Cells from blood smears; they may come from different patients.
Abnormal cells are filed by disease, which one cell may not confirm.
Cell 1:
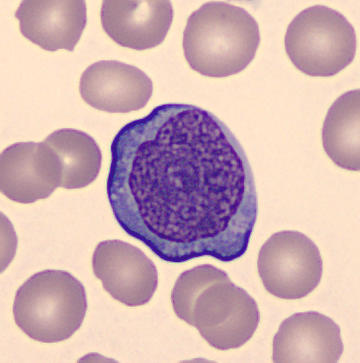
Hyperbasophilic/activated lymphocyte.
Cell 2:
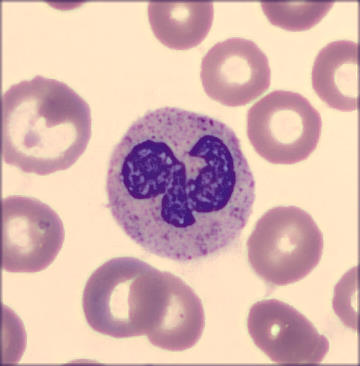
Neutrophil.
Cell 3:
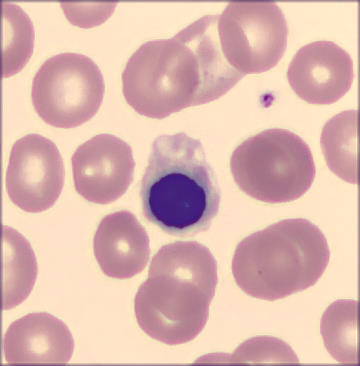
Erythroblast.